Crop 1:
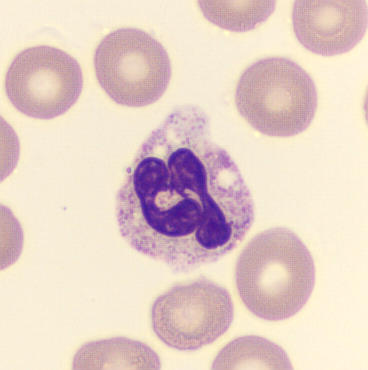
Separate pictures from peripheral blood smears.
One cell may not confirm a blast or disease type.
Neutrophil.
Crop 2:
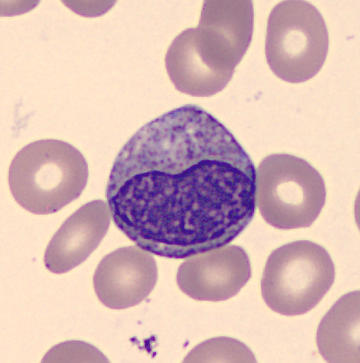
Myelocyte.